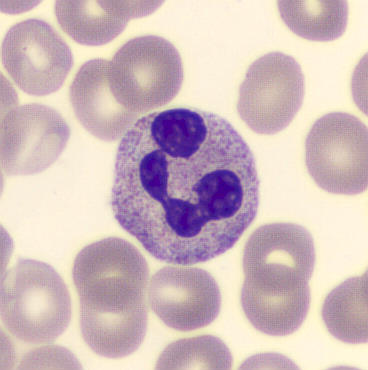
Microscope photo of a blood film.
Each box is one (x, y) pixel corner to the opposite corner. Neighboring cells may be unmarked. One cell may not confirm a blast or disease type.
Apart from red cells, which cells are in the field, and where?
Neutrophil: (108, 106) to (263, 266)